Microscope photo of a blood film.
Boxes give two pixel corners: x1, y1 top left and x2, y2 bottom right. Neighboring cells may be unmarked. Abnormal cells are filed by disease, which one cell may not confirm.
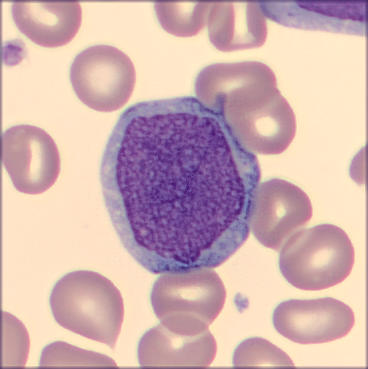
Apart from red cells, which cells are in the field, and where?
Monoblast: x1=97 y1=92 x2=261 y2=277